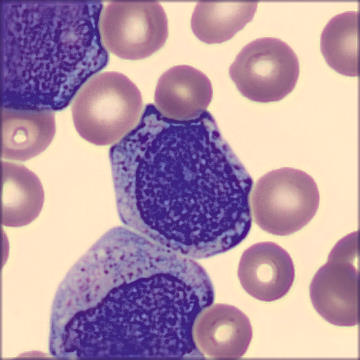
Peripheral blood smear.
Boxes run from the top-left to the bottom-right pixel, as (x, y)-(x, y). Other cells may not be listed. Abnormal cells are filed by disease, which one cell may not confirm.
3 cells are marked: acute promyelocytic leukemia (AML-M3) cell (3).
Acute promyelocytic leukemia (AML-M3) cell: (0, 0)-(121, 150)
Acute promyelocytic leukemia (AML-M3) cell: (49, 225)-(238, 360)
Acute promyelocytic leukemia (AML-M3) cell: (107, 101)-(255, 261)